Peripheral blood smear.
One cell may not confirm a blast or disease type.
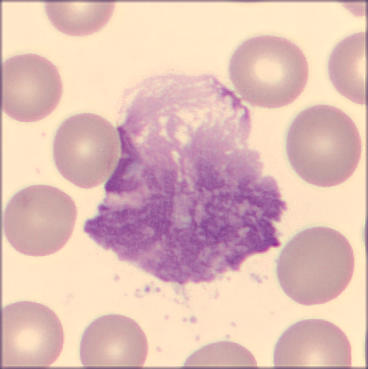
Lysed cell.